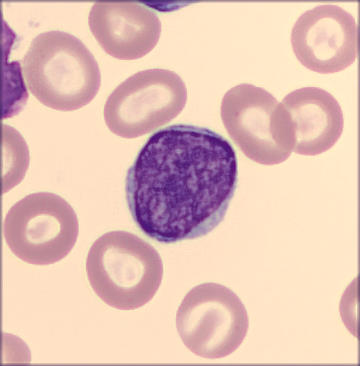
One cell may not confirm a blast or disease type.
Blood smear, cell morphology.
This is a chronic lymphocytic leukemia cell.